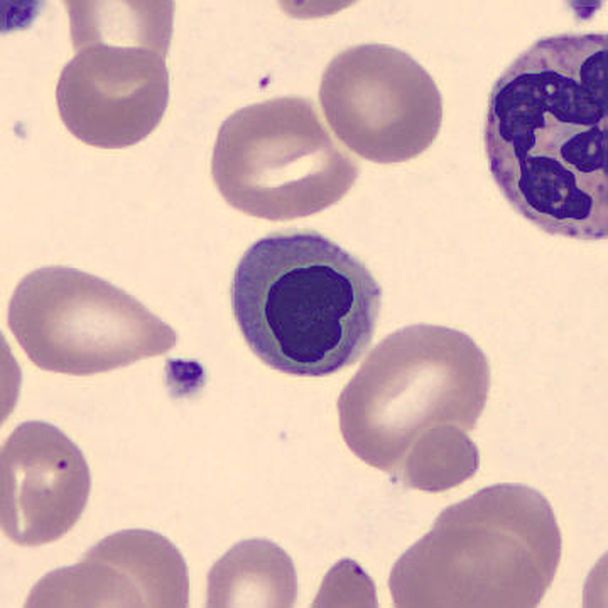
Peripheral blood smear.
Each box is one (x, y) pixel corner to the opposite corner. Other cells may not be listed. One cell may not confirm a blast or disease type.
Erythroblast: (229, 229) to (385, 379)